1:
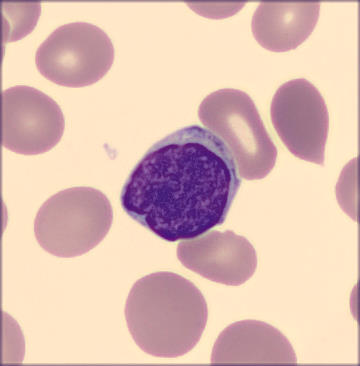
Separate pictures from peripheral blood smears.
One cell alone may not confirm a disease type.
Follicular lymphoma cell.
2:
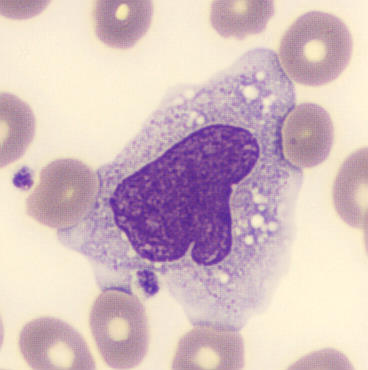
Monocyte.